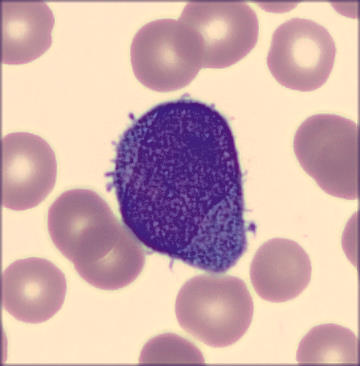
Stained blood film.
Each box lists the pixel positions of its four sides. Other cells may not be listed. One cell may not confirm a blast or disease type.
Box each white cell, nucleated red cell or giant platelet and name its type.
Acute promyelocytic leukemia (AML-M3) cell: left=107, top=97, right=249, bottom=274